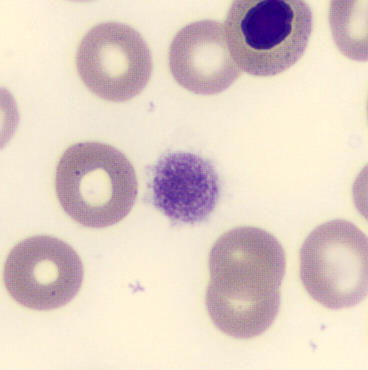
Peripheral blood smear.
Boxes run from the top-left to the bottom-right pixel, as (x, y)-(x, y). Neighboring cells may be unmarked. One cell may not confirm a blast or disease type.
Giant platelet: (146, 151)-(223, 225)
Erythroblast: (224, 0)-(309, 67)